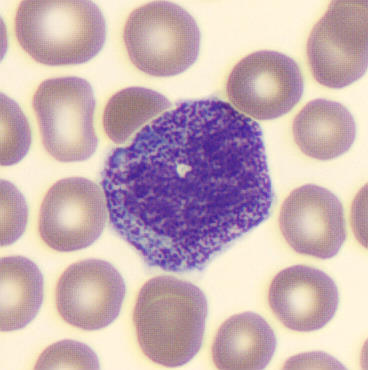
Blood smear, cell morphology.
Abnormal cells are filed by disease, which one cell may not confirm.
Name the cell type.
The cell is a promyelocyte.